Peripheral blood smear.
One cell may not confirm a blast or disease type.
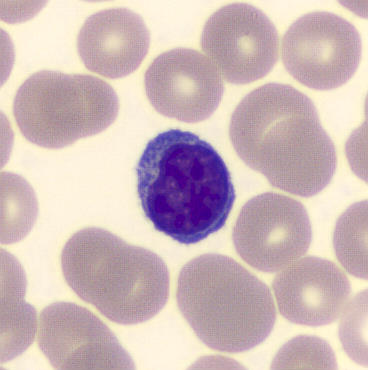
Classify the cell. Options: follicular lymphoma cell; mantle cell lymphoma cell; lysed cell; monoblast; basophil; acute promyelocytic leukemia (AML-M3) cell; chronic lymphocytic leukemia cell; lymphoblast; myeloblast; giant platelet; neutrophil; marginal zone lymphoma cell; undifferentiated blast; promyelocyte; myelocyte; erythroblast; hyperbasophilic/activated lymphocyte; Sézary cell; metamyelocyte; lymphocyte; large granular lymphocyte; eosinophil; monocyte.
Lymphocyte.